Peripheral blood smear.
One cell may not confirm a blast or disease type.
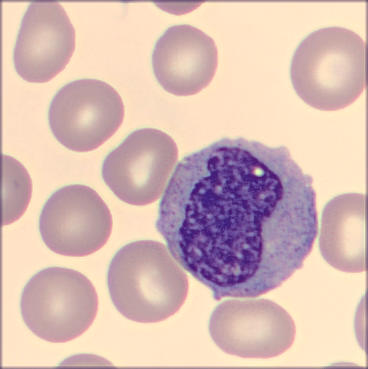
Monocyte.